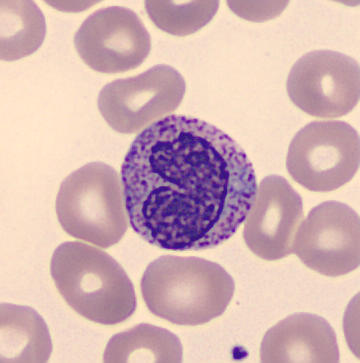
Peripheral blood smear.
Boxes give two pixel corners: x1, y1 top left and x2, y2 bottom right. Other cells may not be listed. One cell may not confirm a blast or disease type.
x1=118 y1=112 x2=257 y2=255: metamyelocyte